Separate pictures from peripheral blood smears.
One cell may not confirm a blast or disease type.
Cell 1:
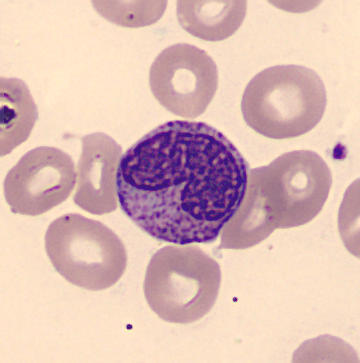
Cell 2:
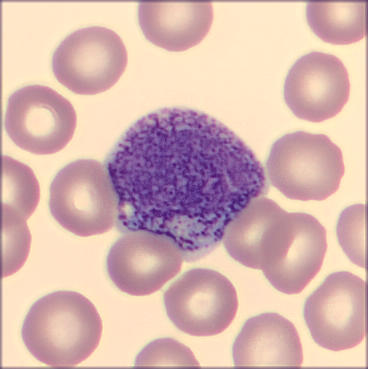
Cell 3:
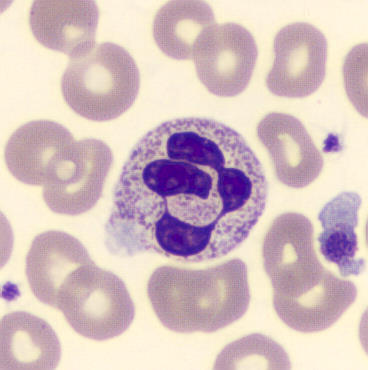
Cell 1: metamyelocyte
Cell 2: myelocyte
Cell 3: neutrophil